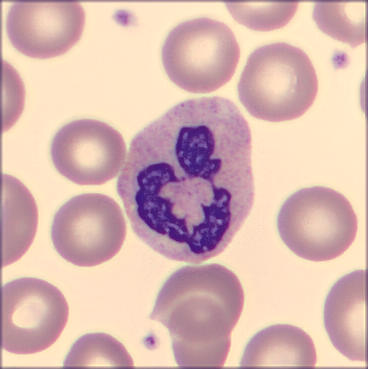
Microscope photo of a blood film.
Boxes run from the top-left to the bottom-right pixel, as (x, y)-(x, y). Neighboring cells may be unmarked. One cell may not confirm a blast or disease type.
(116, 97)-(256, 264): neutrophil